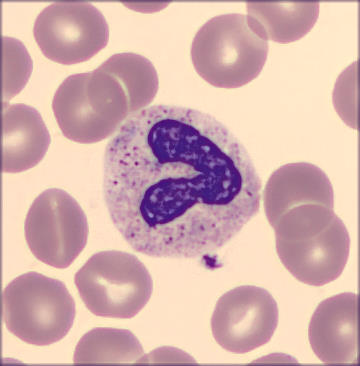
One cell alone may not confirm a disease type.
Microscope photo of a blood film.
Neutrophil.